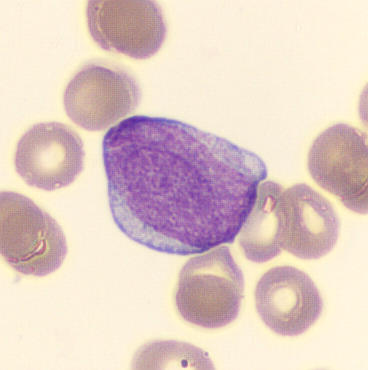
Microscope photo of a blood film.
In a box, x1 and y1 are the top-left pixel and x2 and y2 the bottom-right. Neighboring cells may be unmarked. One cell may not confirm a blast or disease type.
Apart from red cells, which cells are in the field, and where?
Acute promyelocytic leukemia (AML-M3) cell: x1=98 y1=109 x2=265 y2=259